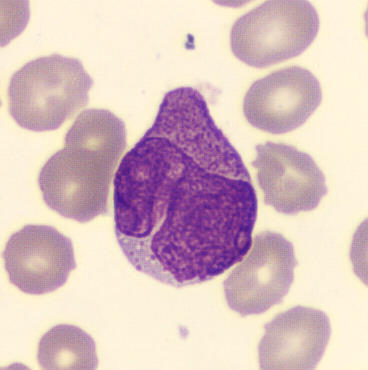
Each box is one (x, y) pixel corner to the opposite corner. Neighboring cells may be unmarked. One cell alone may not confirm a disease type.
Blood smear, cell morphology.
Acute promyelocytic leukemia (AML-M3) cell: (110, 84) to (259, 291)